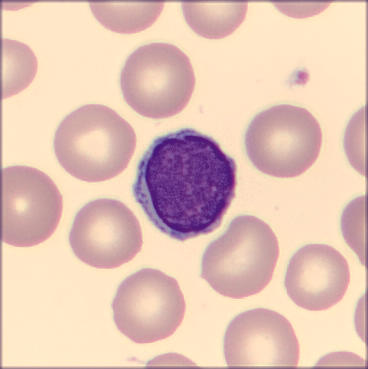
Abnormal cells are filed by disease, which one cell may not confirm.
Stained blood film.
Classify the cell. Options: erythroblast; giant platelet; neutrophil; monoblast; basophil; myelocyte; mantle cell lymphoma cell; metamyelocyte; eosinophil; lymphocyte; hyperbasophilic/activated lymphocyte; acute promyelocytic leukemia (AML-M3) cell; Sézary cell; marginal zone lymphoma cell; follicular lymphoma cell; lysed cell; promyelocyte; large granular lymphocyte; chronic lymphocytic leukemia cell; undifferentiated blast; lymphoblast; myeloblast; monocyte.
Lymphocyte.